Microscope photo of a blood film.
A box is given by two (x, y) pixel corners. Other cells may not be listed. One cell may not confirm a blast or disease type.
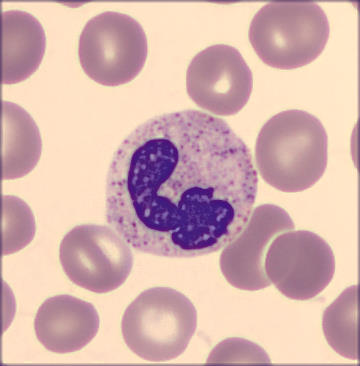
Neutrophil: (101, 108)-(255, 260)